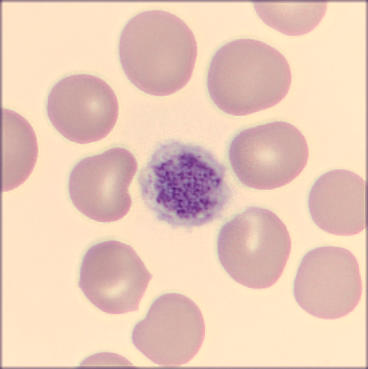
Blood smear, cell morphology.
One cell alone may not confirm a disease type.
The cell is a giant platelet.